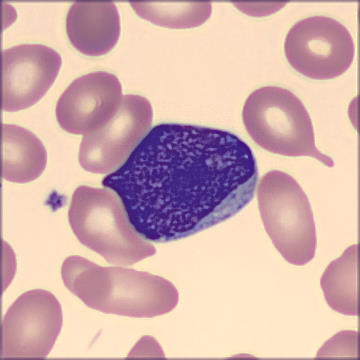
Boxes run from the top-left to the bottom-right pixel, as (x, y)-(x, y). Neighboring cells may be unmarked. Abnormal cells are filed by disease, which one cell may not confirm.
Microscope photo of a blood film.
Undifferentiated blast: (104, 119)-(259, 243)